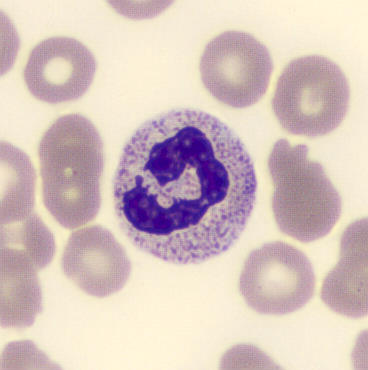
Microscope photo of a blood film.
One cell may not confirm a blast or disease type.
Neutrophil.